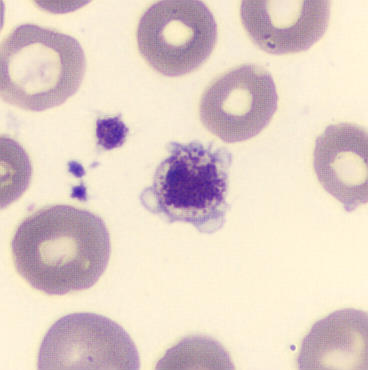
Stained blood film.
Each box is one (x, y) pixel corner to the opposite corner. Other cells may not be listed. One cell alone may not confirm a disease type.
(147, 137) to (234, 235): giant platelet